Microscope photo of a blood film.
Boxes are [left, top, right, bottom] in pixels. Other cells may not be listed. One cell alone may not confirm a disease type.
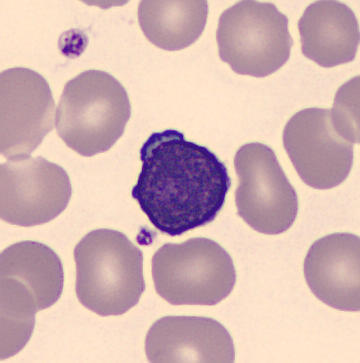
Sézary cell: [130, 126, 229, 236]